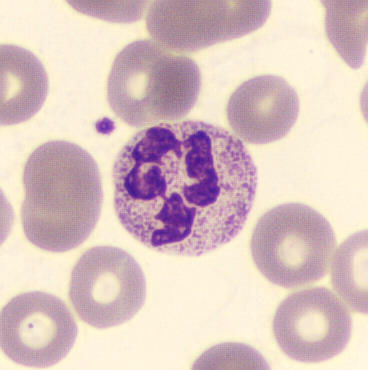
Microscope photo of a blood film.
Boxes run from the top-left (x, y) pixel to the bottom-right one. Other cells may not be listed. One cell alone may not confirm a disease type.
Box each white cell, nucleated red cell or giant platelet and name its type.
Neutrophil: (109, 117) to (259, 260)